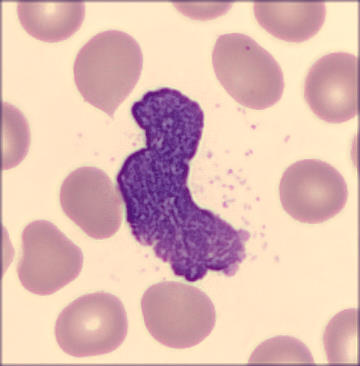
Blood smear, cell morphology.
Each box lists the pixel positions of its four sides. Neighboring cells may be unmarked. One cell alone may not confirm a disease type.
left=116, top=85, right=216, bottom=275: lysed cell